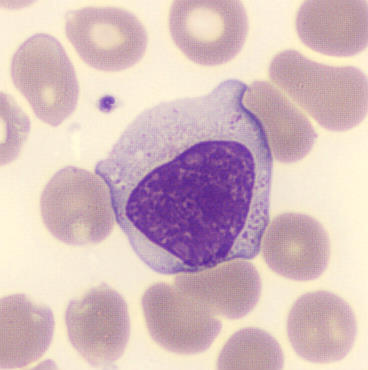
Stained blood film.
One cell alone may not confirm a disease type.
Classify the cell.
The cell is a large granular lymphocyte.